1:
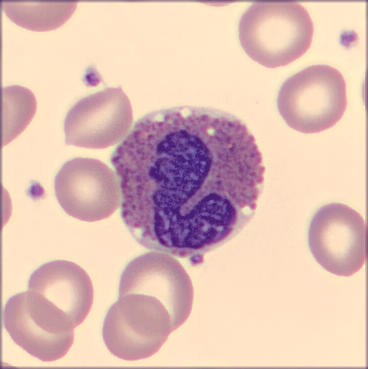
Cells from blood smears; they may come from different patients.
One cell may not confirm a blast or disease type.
Eosinophil.
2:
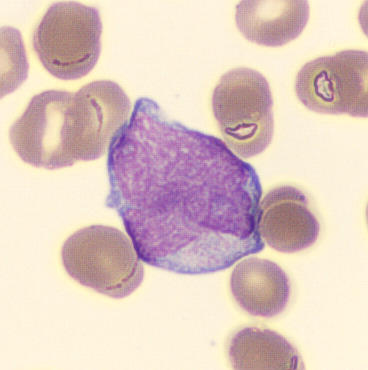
Acute promyelocytic leukemia (AML-M3) cell.
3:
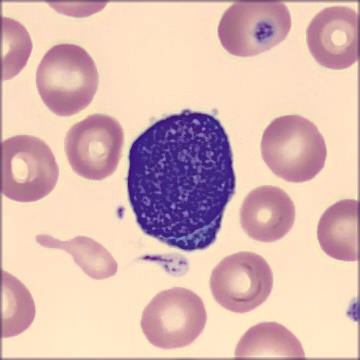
Acute promyelocytic leukemia (AML-M3) cell.